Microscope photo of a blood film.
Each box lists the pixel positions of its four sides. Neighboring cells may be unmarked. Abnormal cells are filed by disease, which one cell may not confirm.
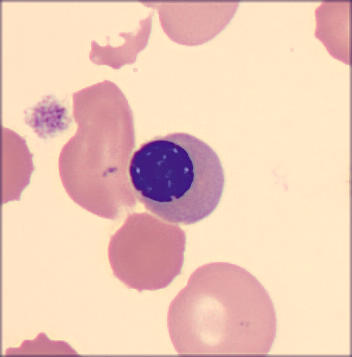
Erythroblast: left=129, top=130, right=225, bottom=224